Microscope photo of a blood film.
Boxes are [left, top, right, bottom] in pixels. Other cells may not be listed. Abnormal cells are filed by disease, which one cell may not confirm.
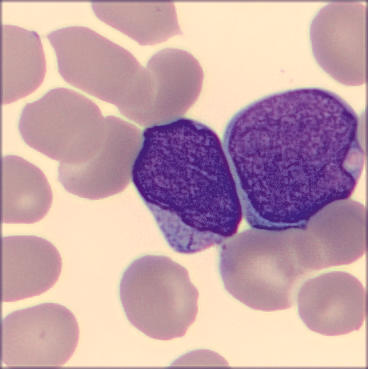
Myeloblast: [130, 116, 242, 255]
Undifferentiated blast: [222, 86, 363, 226]